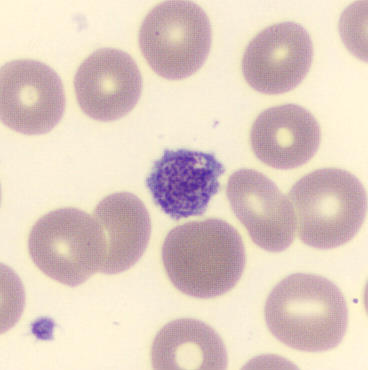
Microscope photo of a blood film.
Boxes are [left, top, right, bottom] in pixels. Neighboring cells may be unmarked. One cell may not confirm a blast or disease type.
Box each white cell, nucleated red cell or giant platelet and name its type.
Giant platelet: [146, 144, 224, 220]